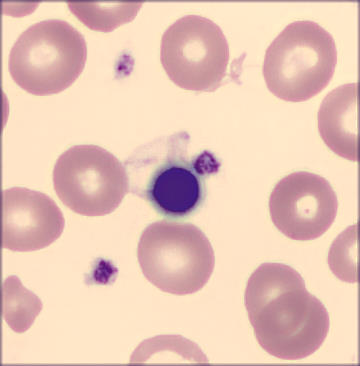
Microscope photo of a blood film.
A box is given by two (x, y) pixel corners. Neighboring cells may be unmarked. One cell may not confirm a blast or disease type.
(129, 131)-(204, 215): erythroblast